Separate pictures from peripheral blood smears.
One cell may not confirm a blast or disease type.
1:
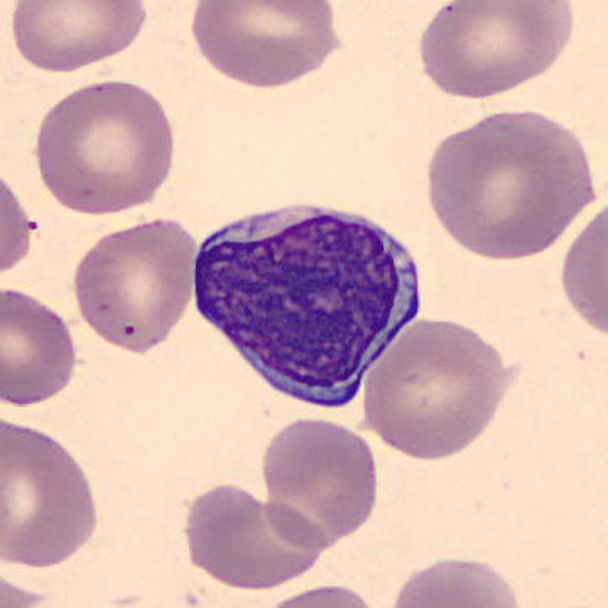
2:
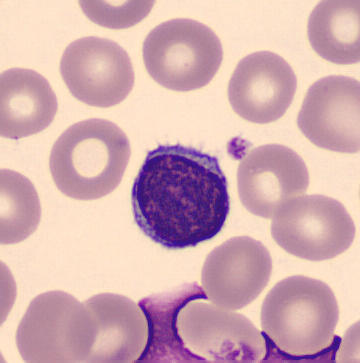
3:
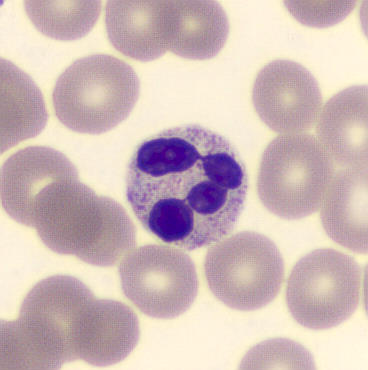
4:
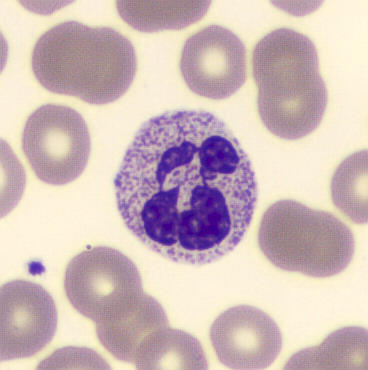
1: marginal zone lymphoma cell
2: chronic lymphocytic leukemia cell
3: neutrophil
4: neutrophil